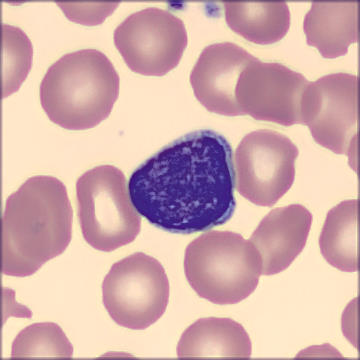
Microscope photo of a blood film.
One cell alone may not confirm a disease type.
Chronic lymphocytic leukemia cell.